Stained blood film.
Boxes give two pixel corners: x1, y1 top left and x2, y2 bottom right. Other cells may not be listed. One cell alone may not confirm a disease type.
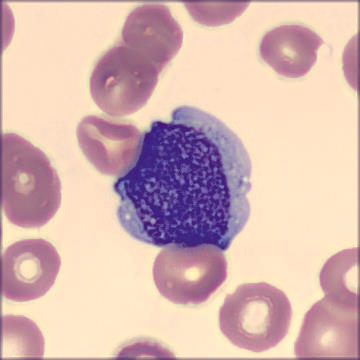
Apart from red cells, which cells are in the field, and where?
Undifferentiated blast: x1=100 y1=338 x2=191 y2=358
Undifferentiated blast: x1=113 y1=105 x2=253 y2=258